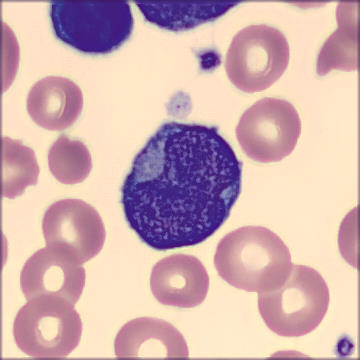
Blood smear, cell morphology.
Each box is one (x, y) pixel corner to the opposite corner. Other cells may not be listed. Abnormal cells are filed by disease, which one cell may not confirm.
(119, 119) to (244, 252): acute promyelocytic leukemia (AML-M3) cell